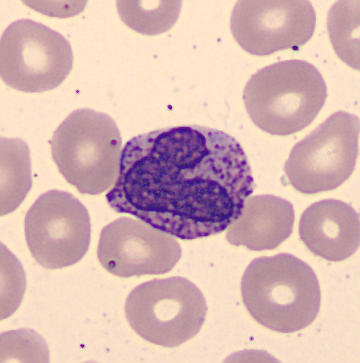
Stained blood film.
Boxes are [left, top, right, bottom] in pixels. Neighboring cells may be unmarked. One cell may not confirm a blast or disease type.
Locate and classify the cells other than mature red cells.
Metamyelocyte: [105, 116, 254, 236]